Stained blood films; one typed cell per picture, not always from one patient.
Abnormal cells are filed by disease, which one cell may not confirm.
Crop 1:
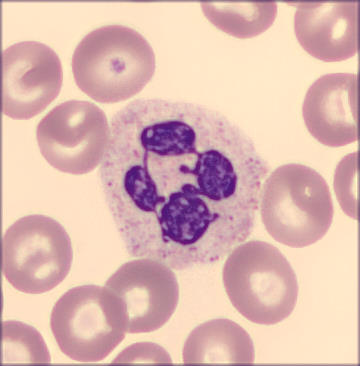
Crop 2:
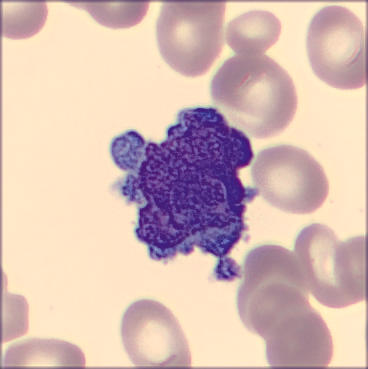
Crop 1: neutrophil
Crop 2: acute promyelocytic leukemia (AML-M3) cell